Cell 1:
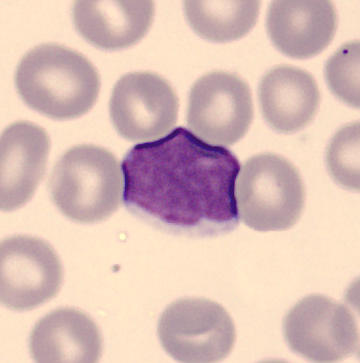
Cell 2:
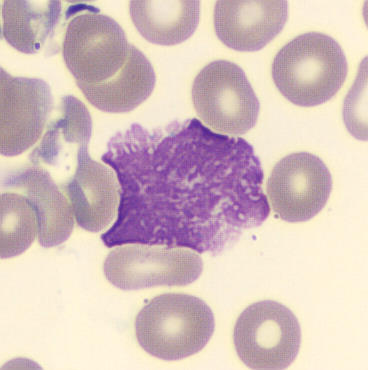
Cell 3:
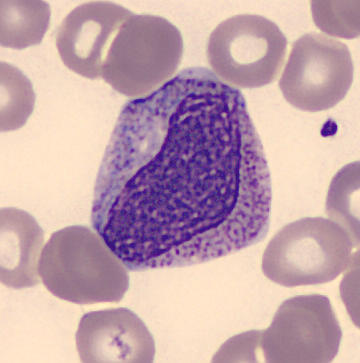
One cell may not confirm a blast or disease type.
Stained blood films; one typed cell per picture, not always from one patient.
Cell 1: follicular lymphoma cell
Cell 2: lysed cell
Cell 3: promyelocyte